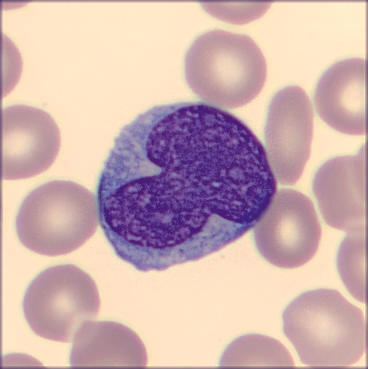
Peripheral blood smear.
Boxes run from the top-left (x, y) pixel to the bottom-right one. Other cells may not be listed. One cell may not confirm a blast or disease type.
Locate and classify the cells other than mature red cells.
Hyperbasophilic/activated lymphocyte: (91, 98) to (276, 273)